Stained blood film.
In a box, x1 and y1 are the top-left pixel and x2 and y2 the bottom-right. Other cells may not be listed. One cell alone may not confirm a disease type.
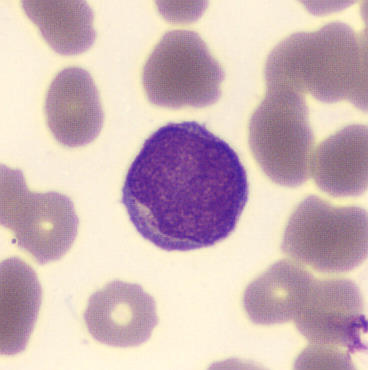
Acute promyelocytic leukemia (AML-M3) cell: x1=120 y1=119 x2=251 y2=253